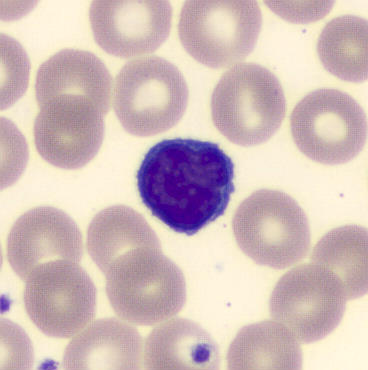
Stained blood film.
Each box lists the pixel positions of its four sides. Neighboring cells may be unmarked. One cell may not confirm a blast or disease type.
Lymphocyte: left=134, top=134, right=237, bottom=236